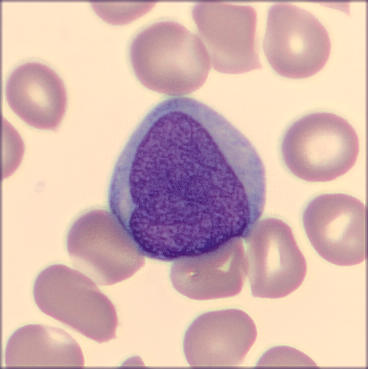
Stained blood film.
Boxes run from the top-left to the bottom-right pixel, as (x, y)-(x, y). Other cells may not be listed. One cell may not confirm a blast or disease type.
(106, 96)-(266, 263): monoblast